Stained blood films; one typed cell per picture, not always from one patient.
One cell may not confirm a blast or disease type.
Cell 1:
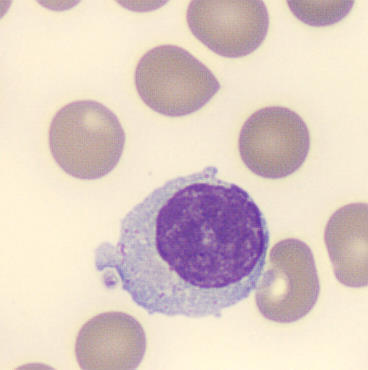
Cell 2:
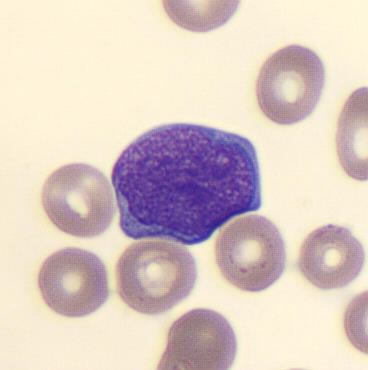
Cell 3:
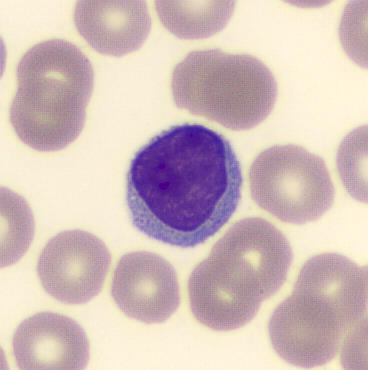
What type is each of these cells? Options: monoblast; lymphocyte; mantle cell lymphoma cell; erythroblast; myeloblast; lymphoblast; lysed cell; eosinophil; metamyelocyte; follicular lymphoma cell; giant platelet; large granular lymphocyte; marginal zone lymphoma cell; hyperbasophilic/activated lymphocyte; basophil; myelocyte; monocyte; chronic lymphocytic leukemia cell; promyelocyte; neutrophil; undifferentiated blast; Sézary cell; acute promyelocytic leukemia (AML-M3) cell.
Cell 1: large granular lymphocyte
Cell 2: myeloblast
Cell 3: lymphocyte